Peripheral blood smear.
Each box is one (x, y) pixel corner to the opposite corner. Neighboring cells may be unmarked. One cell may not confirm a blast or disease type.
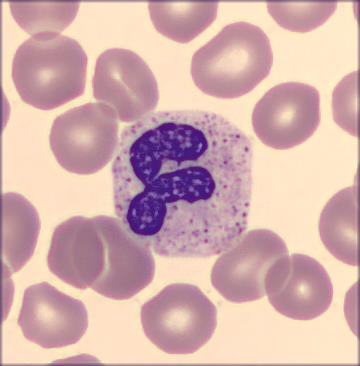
Neutrophil: (110, 106) to (254, 260)